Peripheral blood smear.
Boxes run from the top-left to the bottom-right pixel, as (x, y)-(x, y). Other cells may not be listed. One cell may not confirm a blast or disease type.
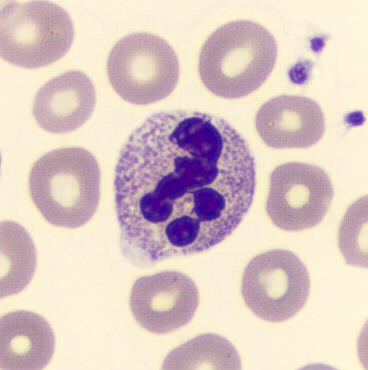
Neutrophil: (107, 107)-(257, 266)